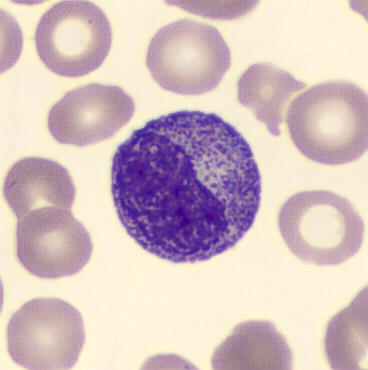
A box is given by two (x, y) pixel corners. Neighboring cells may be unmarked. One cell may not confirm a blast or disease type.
Peripheral blood smear.
Metamyelocyte: (108, 107)-(264, 266)